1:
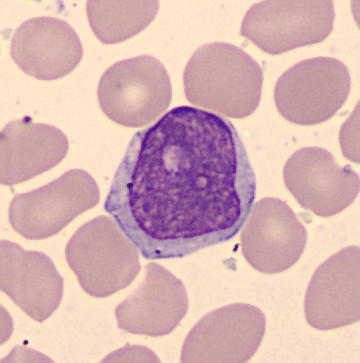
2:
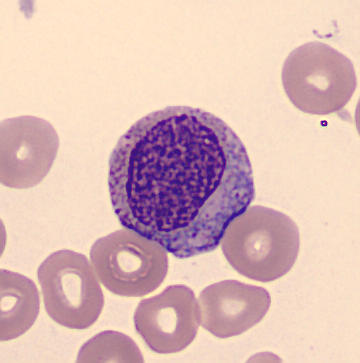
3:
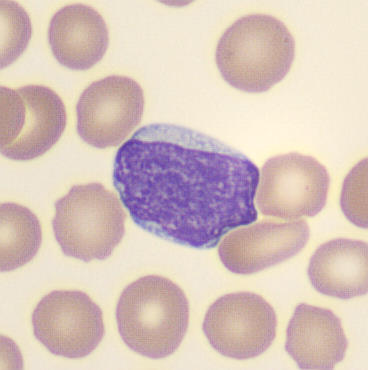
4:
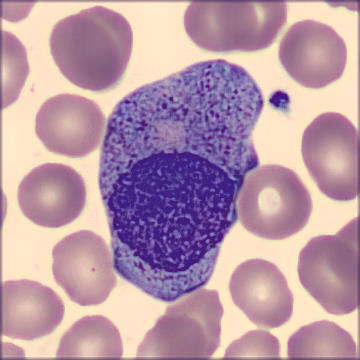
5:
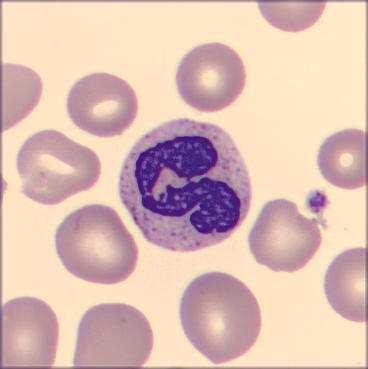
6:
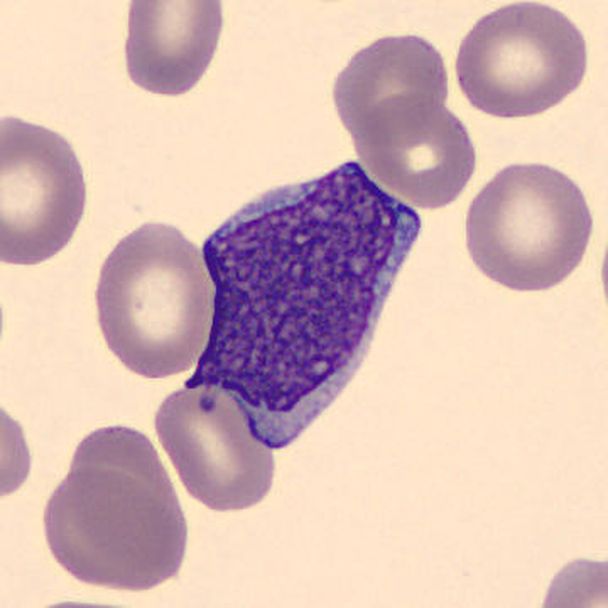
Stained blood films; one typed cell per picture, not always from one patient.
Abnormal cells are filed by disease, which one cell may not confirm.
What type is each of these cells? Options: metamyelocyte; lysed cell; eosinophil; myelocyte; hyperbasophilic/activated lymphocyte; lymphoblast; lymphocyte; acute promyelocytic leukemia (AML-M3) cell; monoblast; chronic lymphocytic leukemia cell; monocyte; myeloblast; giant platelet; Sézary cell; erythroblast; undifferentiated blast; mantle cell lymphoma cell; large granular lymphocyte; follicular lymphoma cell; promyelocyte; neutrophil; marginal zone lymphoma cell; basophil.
1: mantle cell lymphoma cell
2: myelocyte
3: undifferentiated blast
4: acute promyelocytic leukemia (AML-M3) cell
5: neutrophil
6: myeloblast